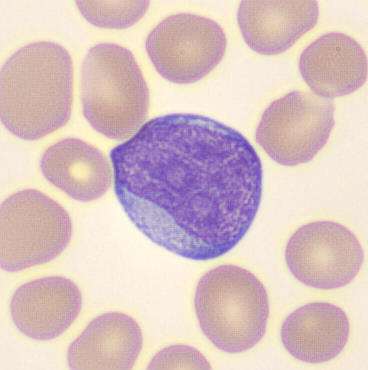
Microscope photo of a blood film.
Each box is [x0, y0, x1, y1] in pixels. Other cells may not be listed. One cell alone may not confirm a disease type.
Undifferentiated blast: [107, 109, 267, 262]